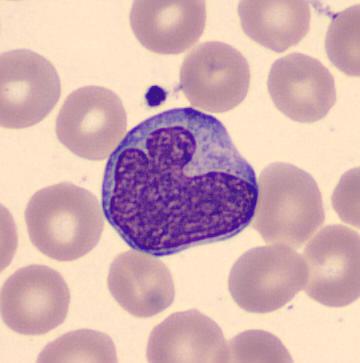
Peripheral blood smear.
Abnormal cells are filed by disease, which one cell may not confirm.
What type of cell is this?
This is a hyperbasophilic/activated lymphocyte.